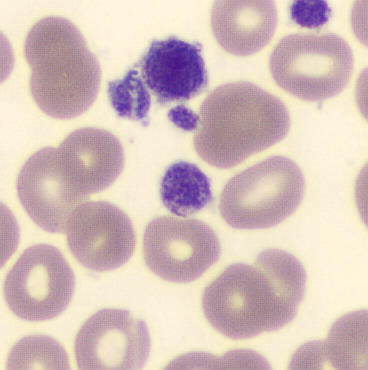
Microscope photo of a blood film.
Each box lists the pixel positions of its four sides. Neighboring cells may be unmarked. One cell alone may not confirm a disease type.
Giant platelet: left=150, top=147, right=226, bottom=218